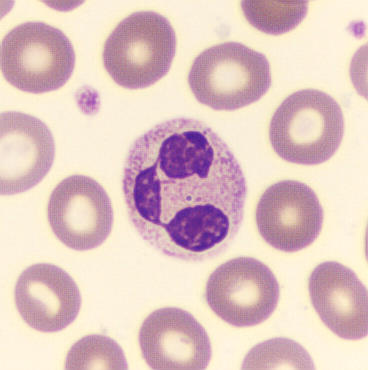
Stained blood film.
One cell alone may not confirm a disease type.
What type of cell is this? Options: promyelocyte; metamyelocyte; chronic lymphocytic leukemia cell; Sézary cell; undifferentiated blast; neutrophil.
Neutrophil.